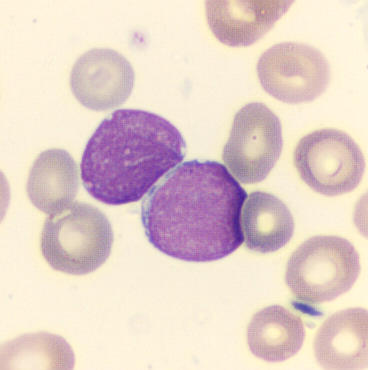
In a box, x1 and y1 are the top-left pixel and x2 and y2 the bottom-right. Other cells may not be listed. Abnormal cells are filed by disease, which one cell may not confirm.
Blood smear, cell morphology.
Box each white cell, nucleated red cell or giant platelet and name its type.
Lymphoblast: x1=78 y1=104 x2=187 y2=206
Lymphoblast: x1=142 y1=158 x2=245 y2=262